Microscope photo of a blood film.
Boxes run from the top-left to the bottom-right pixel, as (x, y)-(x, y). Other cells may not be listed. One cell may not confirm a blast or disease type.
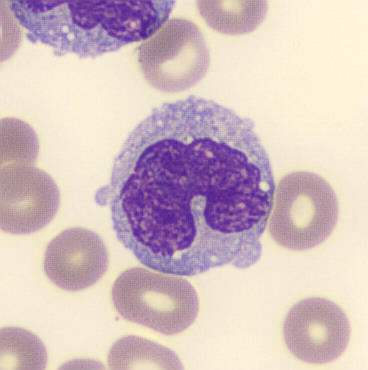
(95, 93)-(280, 279): monocyte